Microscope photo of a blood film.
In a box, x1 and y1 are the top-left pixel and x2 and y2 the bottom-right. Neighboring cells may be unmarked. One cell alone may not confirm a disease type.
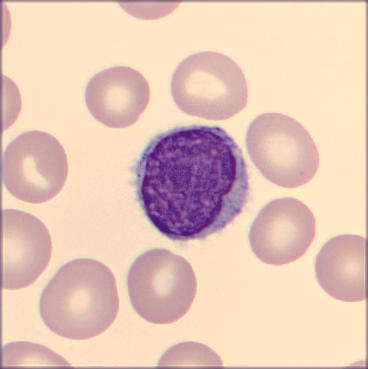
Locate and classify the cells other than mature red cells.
Marginal zone lymphoma cell: x1=131 y1=121 x2=251 y2=241